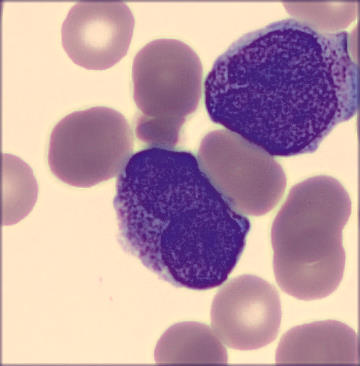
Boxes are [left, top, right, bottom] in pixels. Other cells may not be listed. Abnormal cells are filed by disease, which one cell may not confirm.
Microscope photo of a blood film.
Acute promyelocytic leukemia (AML-M3) cell: [110, 144, 249, 290]
Acute promyelocytic leukemia (AML-M3) cell: [201, 17, 356, 155]